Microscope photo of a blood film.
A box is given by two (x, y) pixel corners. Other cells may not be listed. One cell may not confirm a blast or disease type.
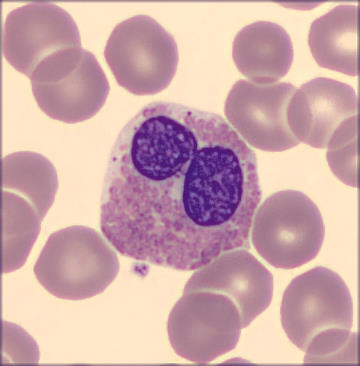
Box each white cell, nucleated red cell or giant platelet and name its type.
Eosinophil: (96, 99)-(260, 272)